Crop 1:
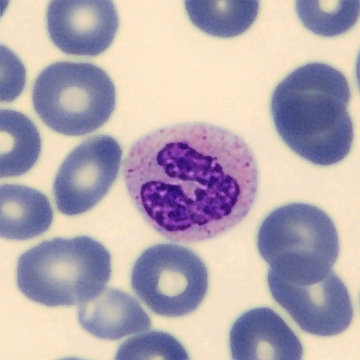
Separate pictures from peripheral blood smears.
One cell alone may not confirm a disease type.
Neutrophil.
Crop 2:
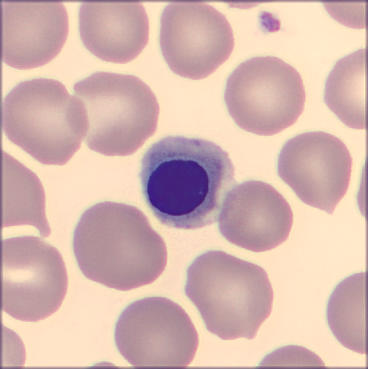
Erythroblast.
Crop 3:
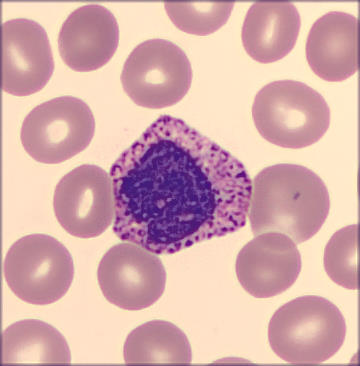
Basophil.